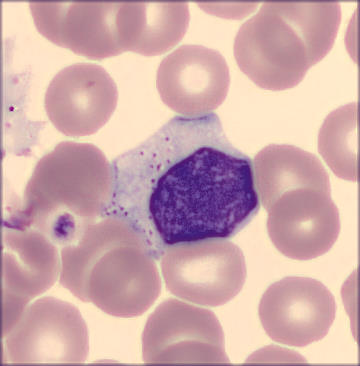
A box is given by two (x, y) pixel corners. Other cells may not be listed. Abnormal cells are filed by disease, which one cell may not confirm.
Stained blood film.
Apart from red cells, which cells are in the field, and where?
Large granular lymphocyte: (108, 113)-(259, 258)